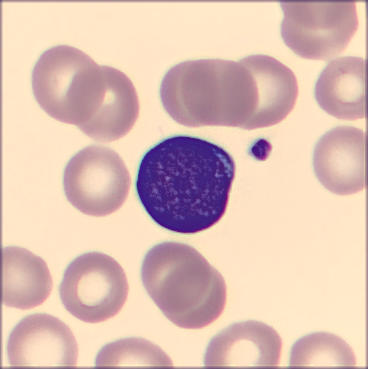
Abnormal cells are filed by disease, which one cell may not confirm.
Peripheral blood smear.
Lymphoblast.